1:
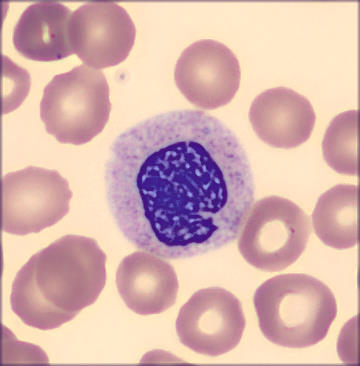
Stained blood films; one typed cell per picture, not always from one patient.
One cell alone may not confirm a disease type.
Neutrophil.
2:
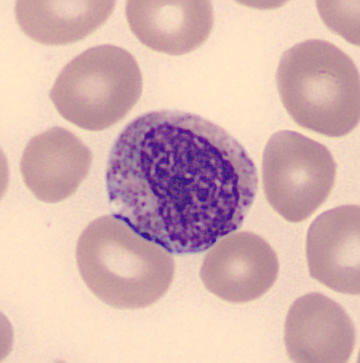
Myelocyte.
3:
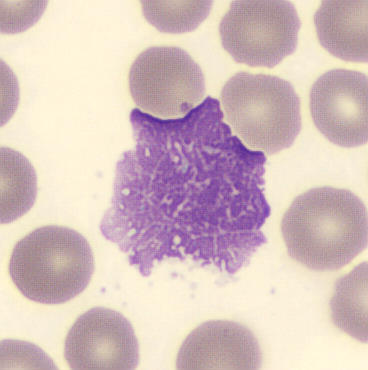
Lysed cell.
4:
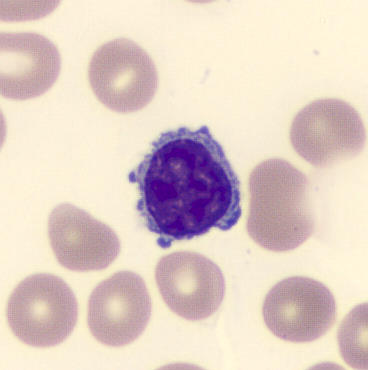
Lymphocyte.